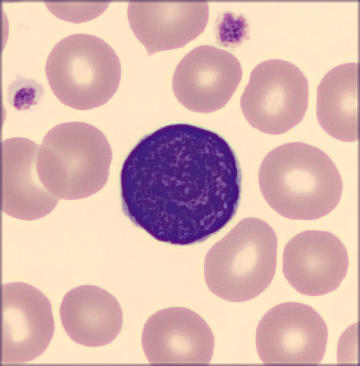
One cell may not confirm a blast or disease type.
Peripheral blood smear.
Sézary cell.